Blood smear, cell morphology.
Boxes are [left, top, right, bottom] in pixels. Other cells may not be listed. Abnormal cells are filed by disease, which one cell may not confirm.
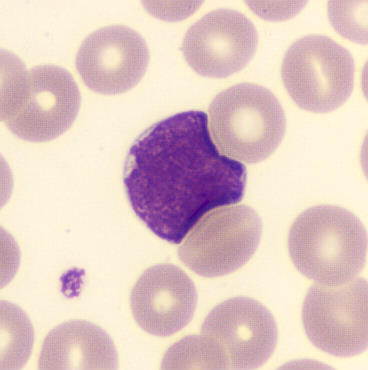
[121, 107, 247, 245]: follicular lymphoma cell